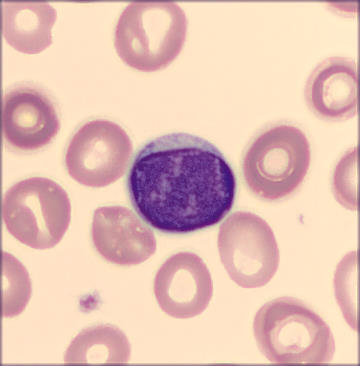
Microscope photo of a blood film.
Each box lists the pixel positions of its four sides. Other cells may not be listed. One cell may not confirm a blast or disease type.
Chronic lymphocytic leukemia cell: left=126, top=130, right=237, bottom=236